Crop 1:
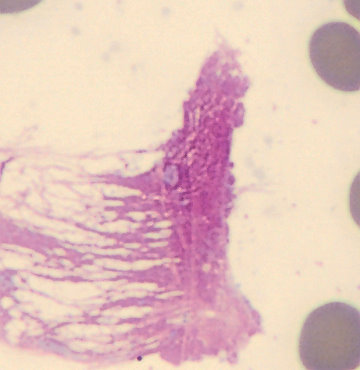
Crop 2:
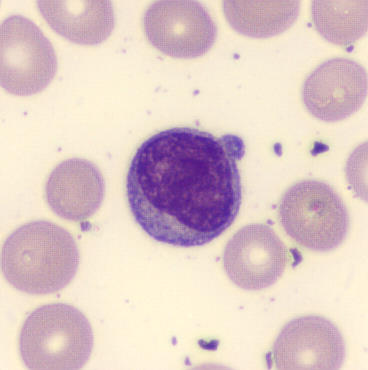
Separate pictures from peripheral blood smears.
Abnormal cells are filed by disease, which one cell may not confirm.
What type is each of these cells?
Crop 1: lysed cell
Crop 2: lymphoblast